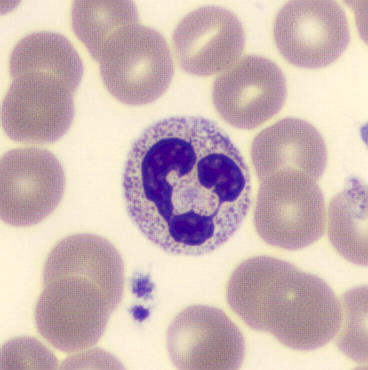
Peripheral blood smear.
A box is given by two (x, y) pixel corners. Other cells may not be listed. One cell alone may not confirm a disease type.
(121, 113)-(254, 259): neutrophil